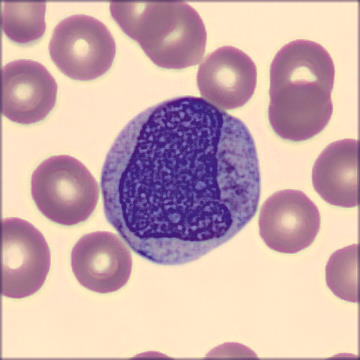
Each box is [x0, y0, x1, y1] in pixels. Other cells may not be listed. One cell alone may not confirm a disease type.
Stained blood film.
Acute promyelocytic leukemia (AML-M3) cell: [98, 96, 262, 267]